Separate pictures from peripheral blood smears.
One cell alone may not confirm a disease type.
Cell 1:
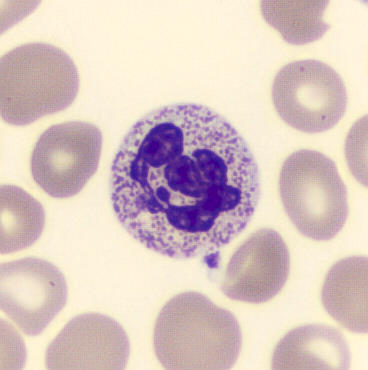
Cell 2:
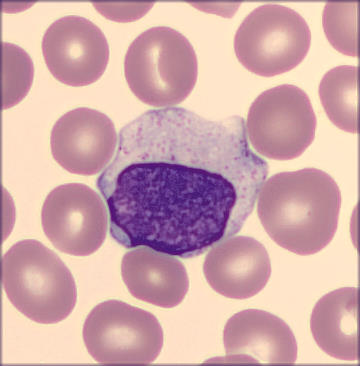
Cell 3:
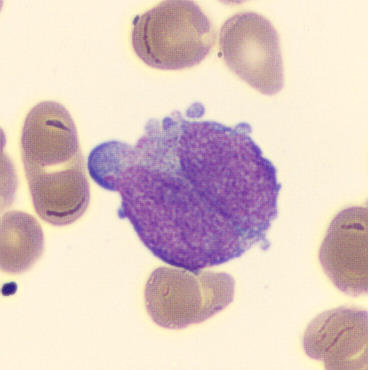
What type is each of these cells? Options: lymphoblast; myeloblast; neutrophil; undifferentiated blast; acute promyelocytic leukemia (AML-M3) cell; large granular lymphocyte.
Cell 1: neutrophil
Cell 2: large granular lymphocyte
Cell 3: acute promyelocytic leukemia (AML-M3) cell